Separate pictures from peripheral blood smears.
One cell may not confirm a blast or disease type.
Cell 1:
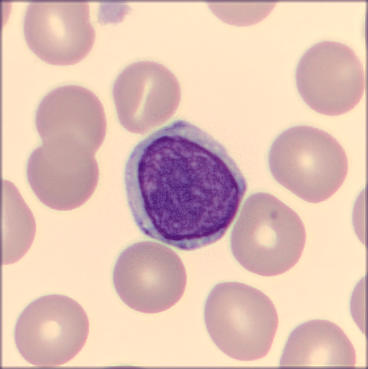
Chronic lymphocytic leukemia cell.
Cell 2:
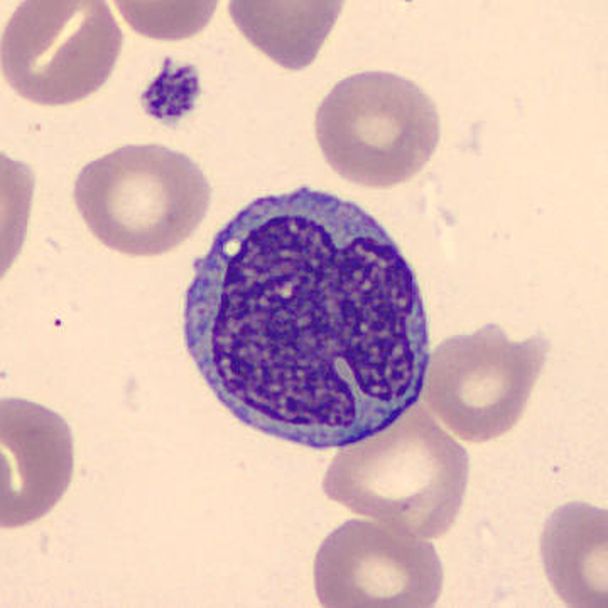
Hyperbasophilic/activated lymphocyte.
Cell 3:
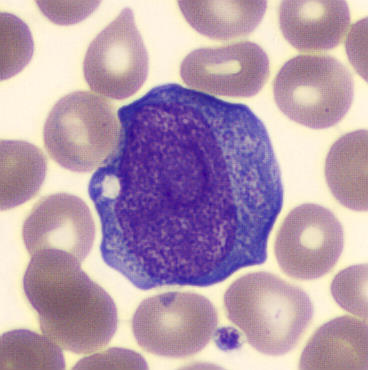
Monoblast.